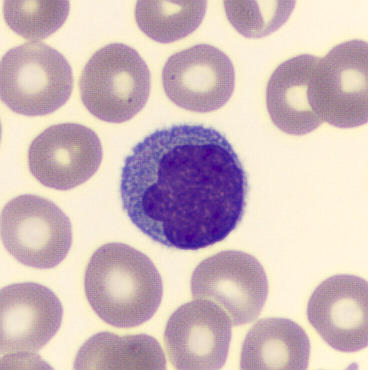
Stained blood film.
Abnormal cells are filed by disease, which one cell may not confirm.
Classified as a monocyte.